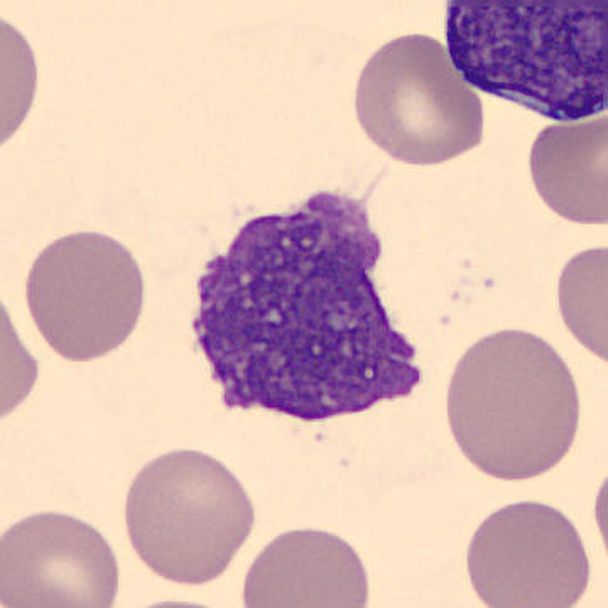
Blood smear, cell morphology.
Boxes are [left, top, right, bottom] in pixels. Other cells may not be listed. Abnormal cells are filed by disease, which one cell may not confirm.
[189, 193, 420, 426]: lysed cell